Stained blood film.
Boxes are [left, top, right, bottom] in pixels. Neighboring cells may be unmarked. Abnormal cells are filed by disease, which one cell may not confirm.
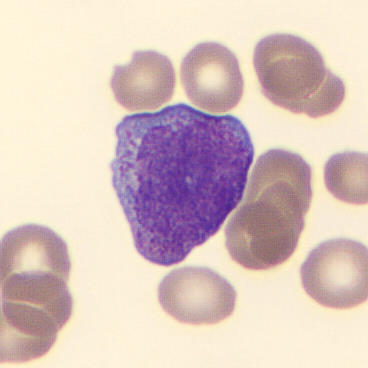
[106, 101, 255, 268]: acute promyelocytic leukemia (AML-M3) cell